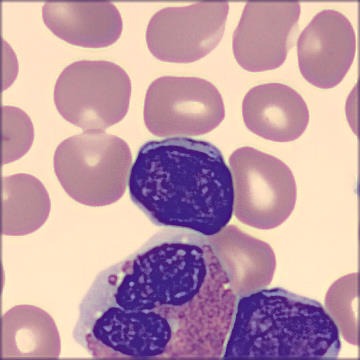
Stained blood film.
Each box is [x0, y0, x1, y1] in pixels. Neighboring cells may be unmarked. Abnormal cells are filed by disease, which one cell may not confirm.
3 cells are marked: chronic lymphocytic leukemia cell (2) and eosinophil (1).
Eosinophil: [59, 239, 227, 360]
Chronic lymphocytic leukemia cell: [128, 134, 234, 236]
Chronic lymphocytic leukemia cell: [221, 284, 344, 359]